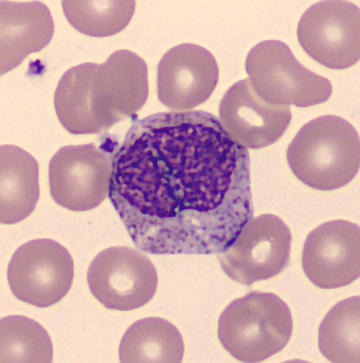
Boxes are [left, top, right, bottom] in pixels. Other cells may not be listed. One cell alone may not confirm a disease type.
Blood smear, cell morphology.
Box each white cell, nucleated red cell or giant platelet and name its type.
Myelocyte: [104, 107, 252, 253]